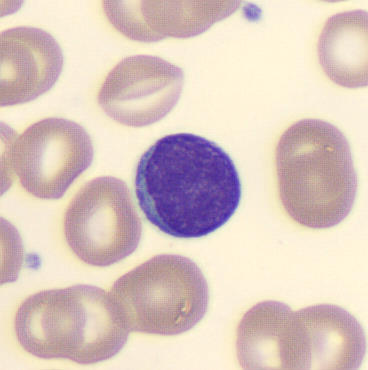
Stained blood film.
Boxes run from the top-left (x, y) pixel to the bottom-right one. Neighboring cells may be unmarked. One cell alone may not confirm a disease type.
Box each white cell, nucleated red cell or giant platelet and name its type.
Lymphocyte: (129, 127) to (247, 241)